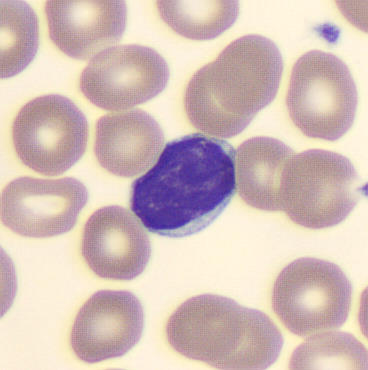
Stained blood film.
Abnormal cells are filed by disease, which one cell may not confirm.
The cell is a chronic lymphocytic leukemia cell.